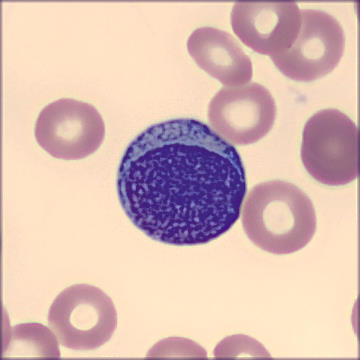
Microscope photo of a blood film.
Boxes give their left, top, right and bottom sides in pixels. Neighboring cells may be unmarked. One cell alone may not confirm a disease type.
left=115, top=115, right=250, bottom=249: myeloblast